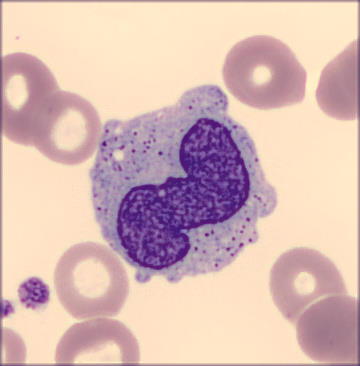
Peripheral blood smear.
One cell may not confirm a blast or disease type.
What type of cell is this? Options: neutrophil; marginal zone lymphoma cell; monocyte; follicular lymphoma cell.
This is a monocyte.